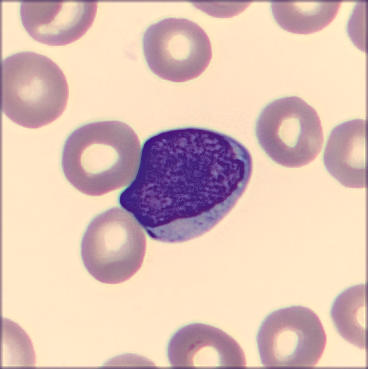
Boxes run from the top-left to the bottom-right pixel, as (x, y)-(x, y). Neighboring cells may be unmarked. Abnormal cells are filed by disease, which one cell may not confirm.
Microscope photo of a blood film.
Lymphocyte: (119, 122)-(254, 244)